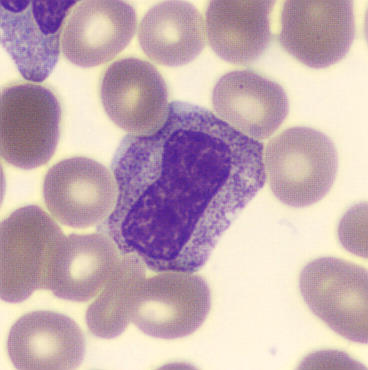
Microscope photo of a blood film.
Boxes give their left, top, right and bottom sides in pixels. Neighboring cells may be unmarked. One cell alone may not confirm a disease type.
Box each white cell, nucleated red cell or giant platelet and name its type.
Metamyelocyte: left=100, top=100, right=269, bottom=276